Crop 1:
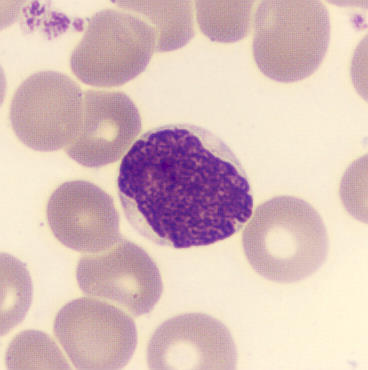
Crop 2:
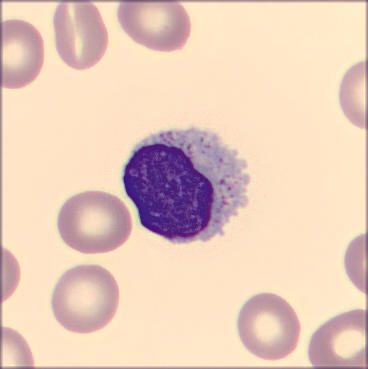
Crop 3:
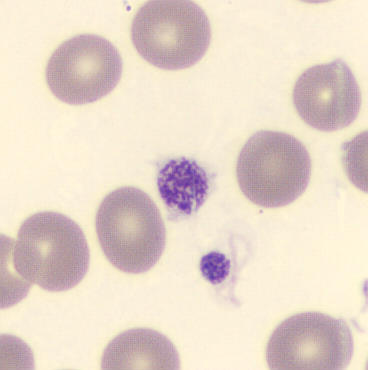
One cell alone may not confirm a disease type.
Separate pictures from peripheral blood smears.
Crop 1: myeloblast
Crop 2: large granular lymphocyte
Crop 3: giant platelet